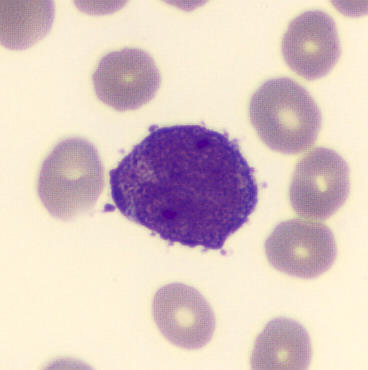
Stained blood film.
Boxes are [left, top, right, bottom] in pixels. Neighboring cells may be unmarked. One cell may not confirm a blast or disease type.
[105, 119, 259, 253]: acute promyelocytic leukemia (AML-M3) cell